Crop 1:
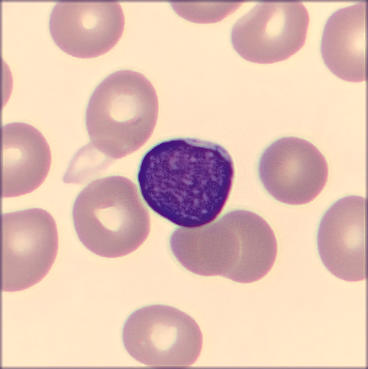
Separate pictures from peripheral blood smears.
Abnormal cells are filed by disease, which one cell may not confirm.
Lymphoblast.
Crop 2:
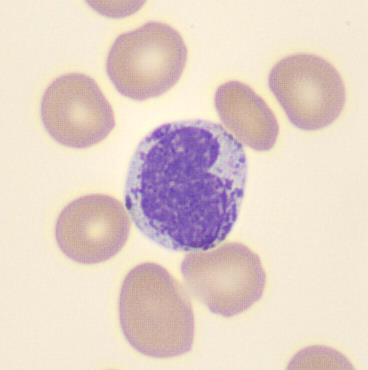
Basophil.